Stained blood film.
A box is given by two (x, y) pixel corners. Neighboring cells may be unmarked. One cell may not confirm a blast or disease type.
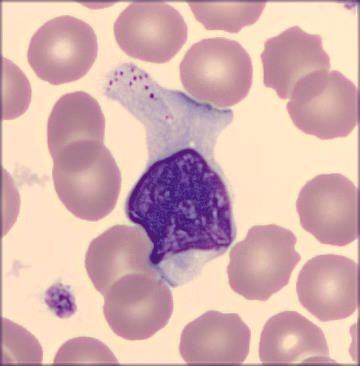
(125, 88)-(235, 290): large granular lymphocyte
(326, 2)-(359, 14): large granular lymphocyte